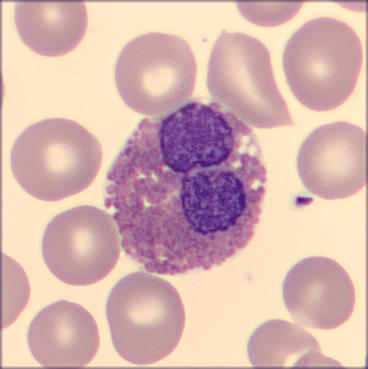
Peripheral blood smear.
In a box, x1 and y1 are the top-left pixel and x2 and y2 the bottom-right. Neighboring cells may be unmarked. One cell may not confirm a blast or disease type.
x1=102 y1=99 x2=266 y2=277: eosinophil